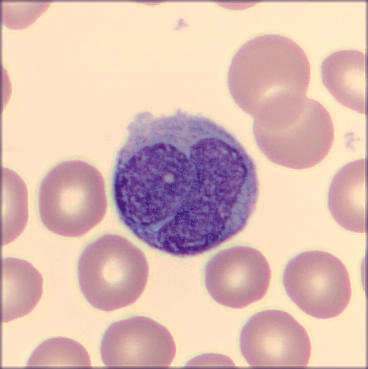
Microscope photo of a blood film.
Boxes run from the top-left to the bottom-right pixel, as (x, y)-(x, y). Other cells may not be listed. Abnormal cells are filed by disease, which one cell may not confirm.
Monocyte: (110, 108)-(259, 258)